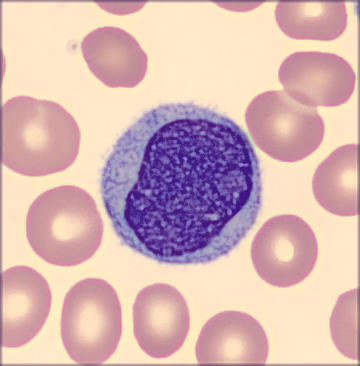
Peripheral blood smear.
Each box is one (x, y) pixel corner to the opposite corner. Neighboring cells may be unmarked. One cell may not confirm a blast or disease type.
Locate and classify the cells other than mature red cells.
Marginal zone lymphoma cell: (98, 100) to (264, 268)